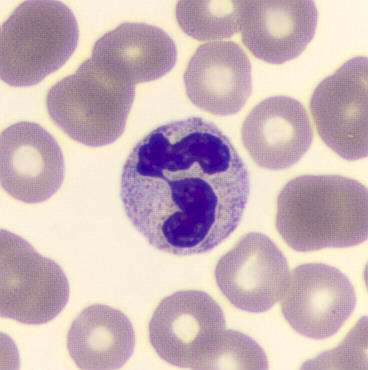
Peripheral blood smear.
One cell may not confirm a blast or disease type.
The cell is a neutrophil.